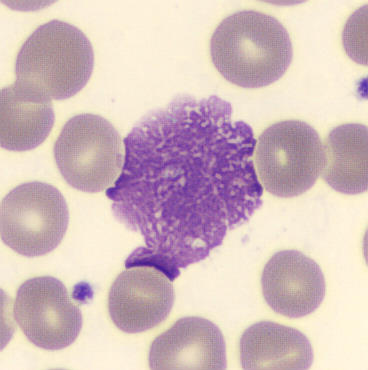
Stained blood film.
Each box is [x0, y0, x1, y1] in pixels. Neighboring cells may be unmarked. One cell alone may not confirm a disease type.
Lysed cell: [106, 93, 263, 282]